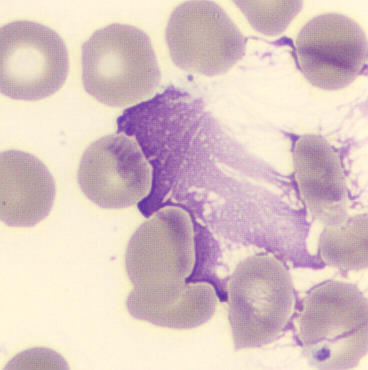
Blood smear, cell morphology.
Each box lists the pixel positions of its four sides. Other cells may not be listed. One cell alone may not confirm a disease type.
left=122, top=91, right=299, bottom=309: lysed cell